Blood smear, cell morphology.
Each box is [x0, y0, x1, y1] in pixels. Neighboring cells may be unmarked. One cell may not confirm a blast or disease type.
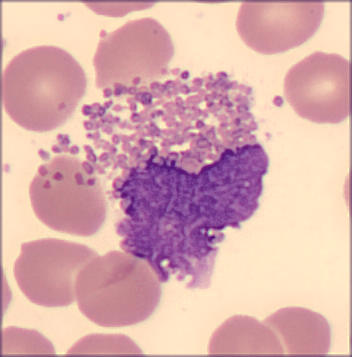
[89, 57, 270, 291]: eosinophil